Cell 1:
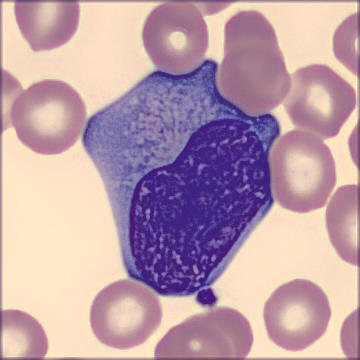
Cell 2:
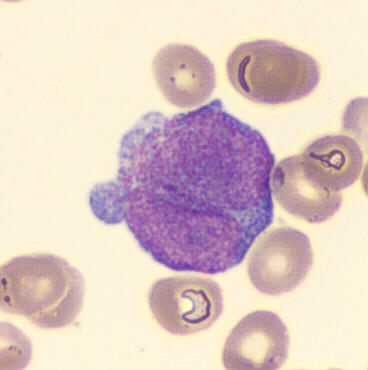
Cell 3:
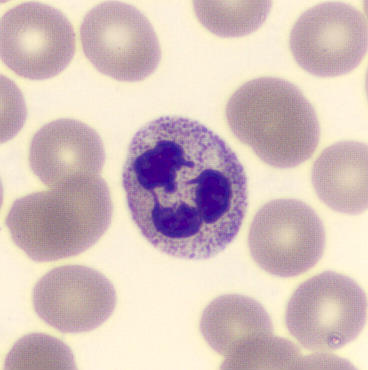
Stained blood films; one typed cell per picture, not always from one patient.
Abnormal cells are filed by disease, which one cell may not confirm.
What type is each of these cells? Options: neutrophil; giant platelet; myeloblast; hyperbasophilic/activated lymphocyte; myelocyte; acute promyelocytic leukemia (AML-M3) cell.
Cell 1: hyperbasophilic/activated lymphocyte
Cell 2: acute promyelocytic leukemia (AML-M3) cell
Cell 3: neutrophil